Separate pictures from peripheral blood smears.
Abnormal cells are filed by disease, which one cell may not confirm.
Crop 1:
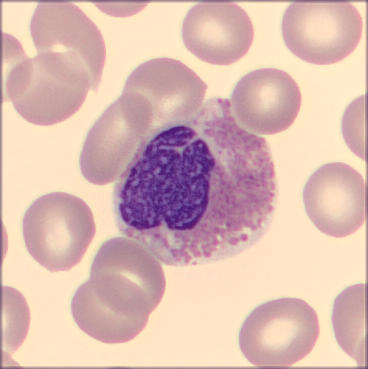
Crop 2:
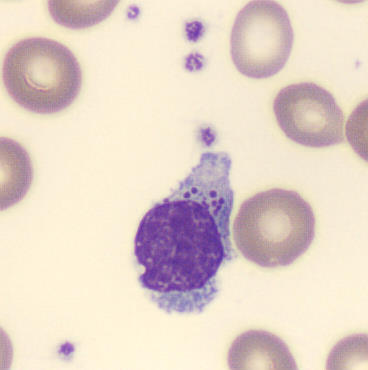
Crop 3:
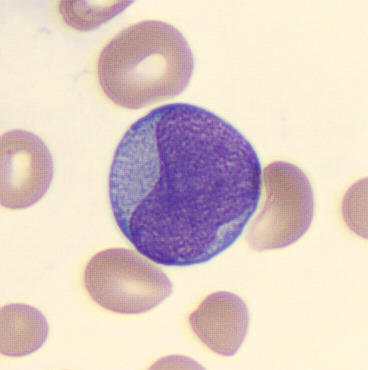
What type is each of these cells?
Crop 1: eosinophil
Crop 2: large granular lymphocyte
Crop 3: myeloblast